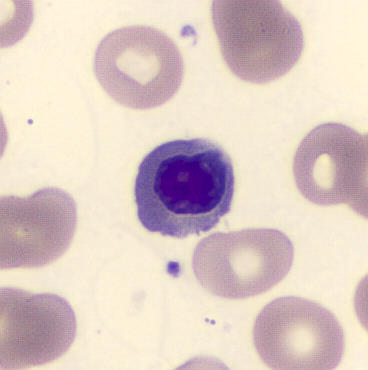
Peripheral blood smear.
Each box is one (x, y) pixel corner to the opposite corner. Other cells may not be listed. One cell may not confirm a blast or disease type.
Erythroblast: (131, 135) to (237, 239)